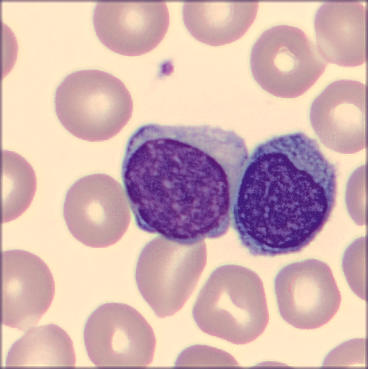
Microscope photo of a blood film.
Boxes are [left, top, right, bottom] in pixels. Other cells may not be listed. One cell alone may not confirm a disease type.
Chronic lymphocytic leukemia cell: [121, 121, 246, 246]
Chronic lymphocytic leukemia cell: [233, 132, 336, 257]